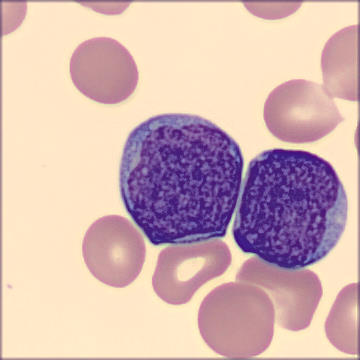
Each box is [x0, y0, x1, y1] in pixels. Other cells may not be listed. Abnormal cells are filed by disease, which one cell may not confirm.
Peripheral blood smear.
[117, 111, 246, 246]: undifferentiated blast
[234, 148, 349, 270]: undifferentiated blast